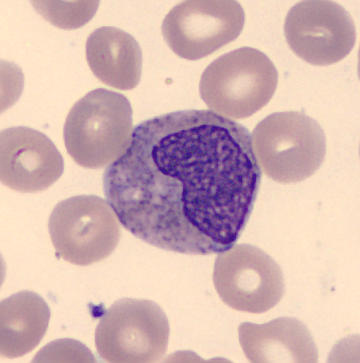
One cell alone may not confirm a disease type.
Microscope photo of a blood film.
The cell is a myelocyte.